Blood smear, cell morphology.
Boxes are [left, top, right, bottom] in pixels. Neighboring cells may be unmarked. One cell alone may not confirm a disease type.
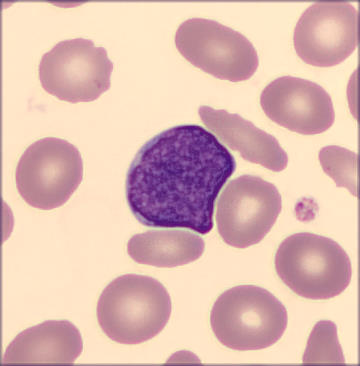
[124, 121, 235, 235]: lymphoblast